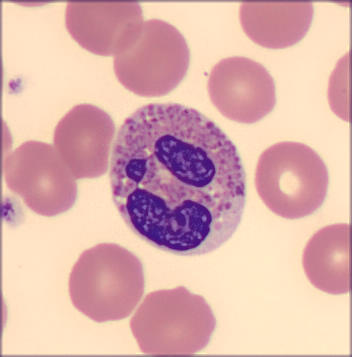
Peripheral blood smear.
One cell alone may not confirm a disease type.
Eosinophil.